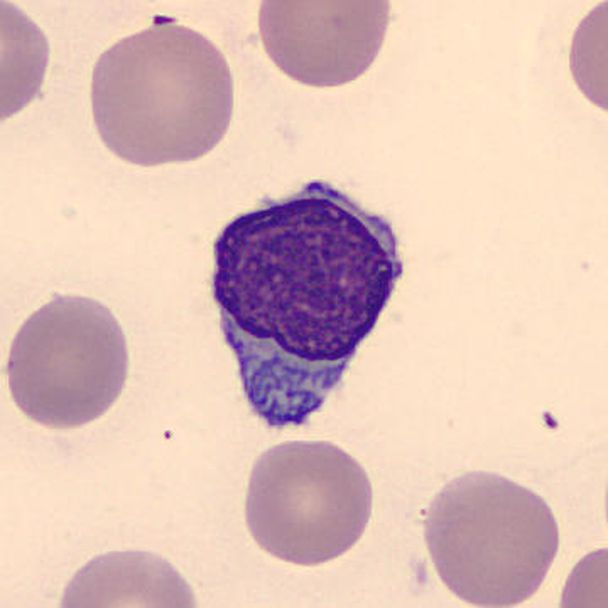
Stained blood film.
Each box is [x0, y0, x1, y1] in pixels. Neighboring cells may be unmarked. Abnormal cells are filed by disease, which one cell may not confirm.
[209, 177, 404, 429]: lymphocyte